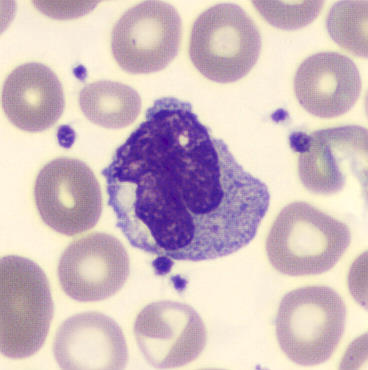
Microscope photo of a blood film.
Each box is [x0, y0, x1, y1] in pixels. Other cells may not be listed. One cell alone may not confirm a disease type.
[99, 96, 270, 264]: monocyte